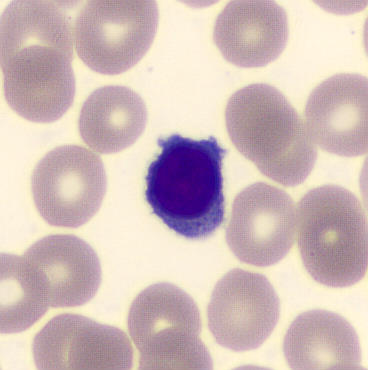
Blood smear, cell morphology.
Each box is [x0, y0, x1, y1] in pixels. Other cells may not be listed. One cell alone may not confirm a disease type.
Lymphocyte: [143, 131, 228, 240]